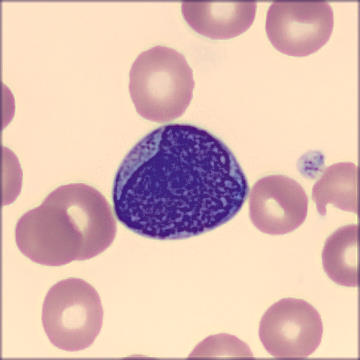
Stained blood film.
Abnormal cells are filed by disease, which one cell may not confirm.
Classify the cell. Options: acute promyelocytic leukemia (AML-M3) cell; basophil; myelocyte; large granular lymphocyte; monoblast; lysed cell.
Acute promyelocytic leukemia (AML-M3) cell.